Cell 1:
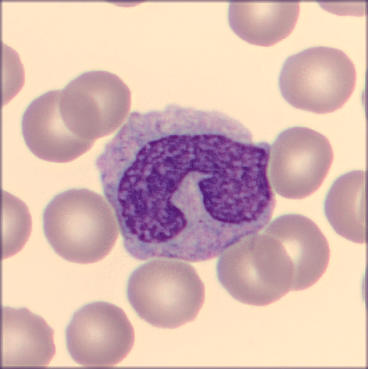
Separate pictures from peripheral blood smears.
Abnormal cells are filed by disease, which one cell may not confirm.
Monocyte.
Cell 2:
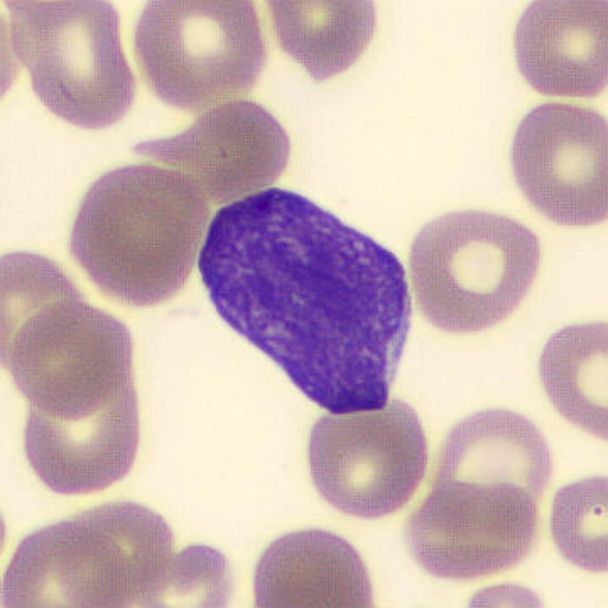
Undifferentiated blast.